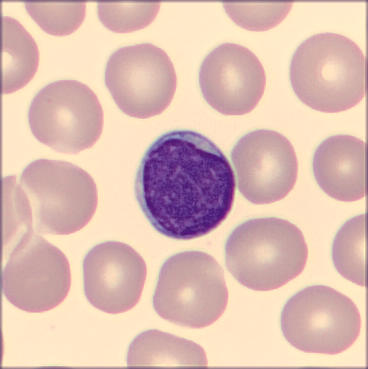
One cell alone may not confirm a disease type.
Peripheral blood smear.
Chronic lymphocytic leukemia cell.